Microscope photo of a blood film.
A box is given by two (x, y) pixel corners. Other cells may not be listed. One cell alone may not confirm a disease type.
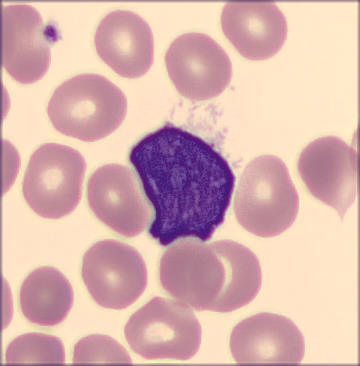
Lysed cell: (128, 114)-(236, 246)